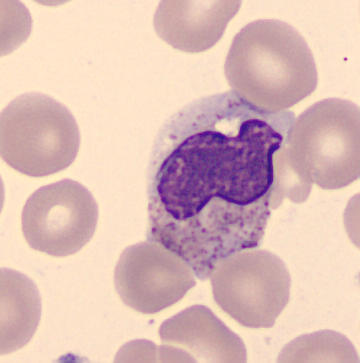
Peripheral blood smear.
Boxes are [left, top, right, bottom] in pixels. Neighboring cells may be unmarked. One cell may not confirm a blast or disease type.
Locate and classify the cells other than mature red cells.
Metamyelocyte: [145, 90, 297, 278]